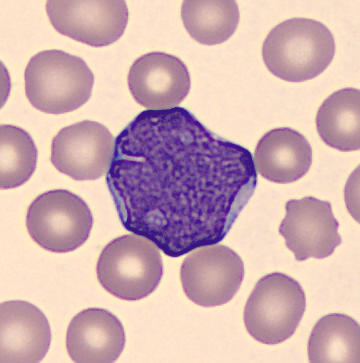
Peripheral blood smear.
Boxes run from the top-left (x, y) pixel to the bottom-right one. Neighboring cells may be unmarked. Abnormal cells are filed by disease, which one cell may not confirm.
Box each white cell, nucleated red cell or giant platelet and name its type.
Lymphoblast: (104, 102) to (258, 257)